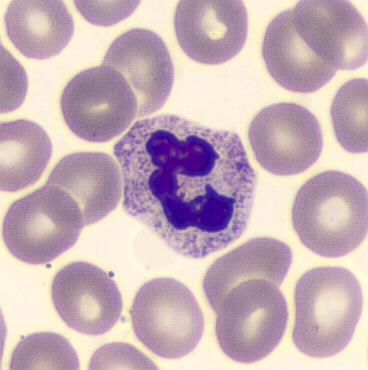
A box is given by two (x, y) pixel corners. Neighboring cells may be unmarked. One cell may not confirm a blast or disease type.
Stained blood film.
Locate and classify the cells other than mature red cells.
Neutrophil: (113, 110)-(259, 261)